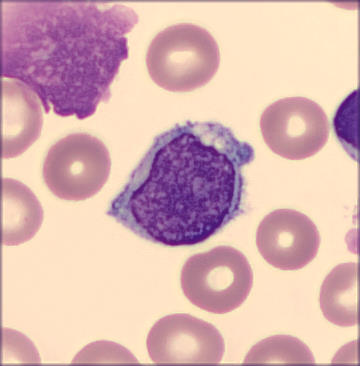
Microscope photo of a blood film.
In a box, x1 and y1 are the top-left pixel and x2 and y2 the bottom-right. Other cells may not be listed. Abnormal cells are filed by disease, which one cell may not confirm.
x1=0 y1=0 x2=106 y2=131: lysed cell
x1=107 y1=119 x2=253 y2=248: chronic lymphocytic leukemia cell